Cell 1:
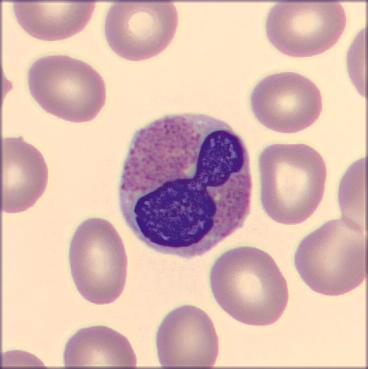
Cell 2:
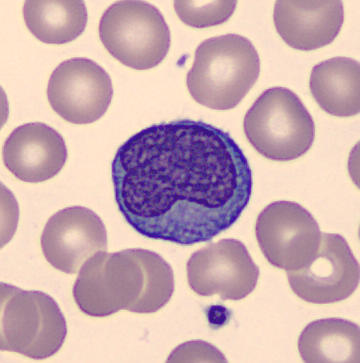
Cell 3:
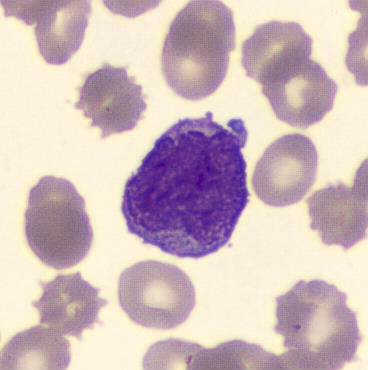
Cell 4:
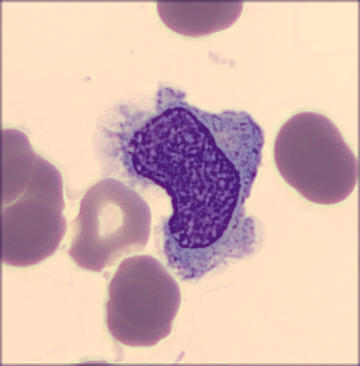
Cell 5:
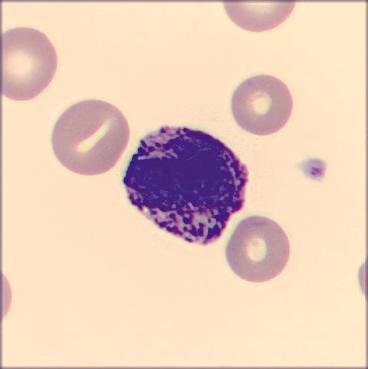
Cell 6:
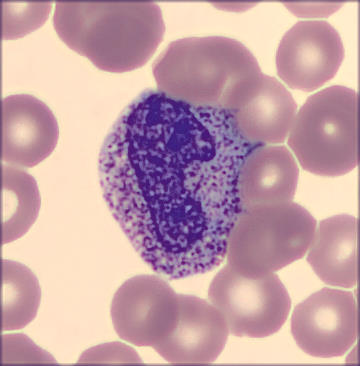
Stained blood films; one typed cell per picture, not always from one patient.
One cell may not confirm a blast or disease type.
Cell 1: eosinophil
Cell 2: hyperbasophilic/activated lymphocyte
Cell 3: acute promyelocytic leukemia (AML-M3) cell
Cell 4: monocyte
Cell 5: basophil
Cell 6: metamyelocyte